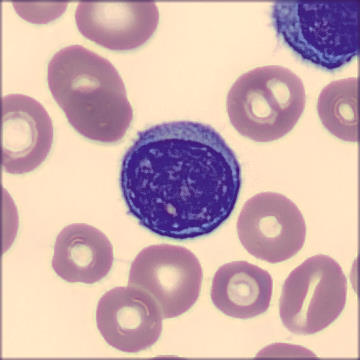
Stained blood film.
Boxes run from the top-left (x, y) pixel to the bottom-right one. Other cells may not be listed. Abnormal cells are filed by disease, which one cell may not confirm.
(119, 117) to (244, 242): lymphocyte